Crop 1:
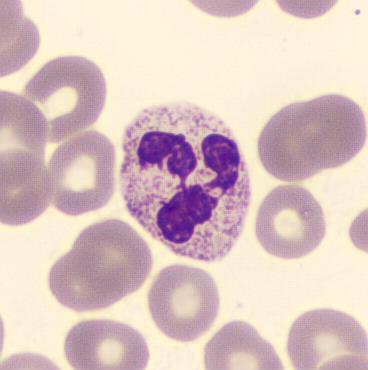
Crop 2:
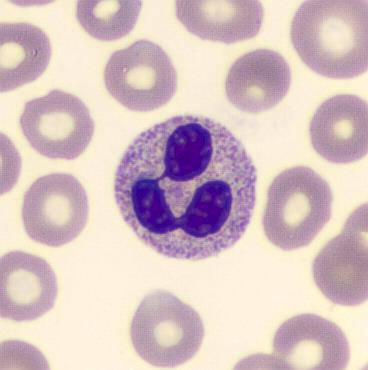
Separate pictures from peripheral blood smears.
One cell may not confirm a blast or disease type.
Crop 1: neutrophil
Crop 2: neutrophil